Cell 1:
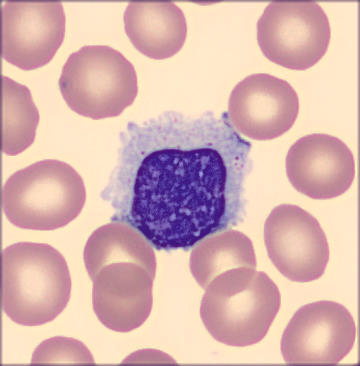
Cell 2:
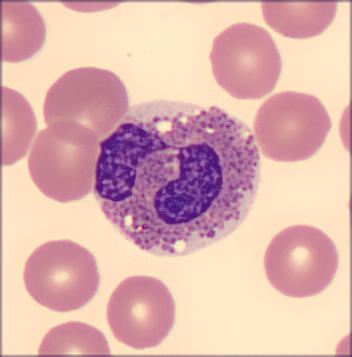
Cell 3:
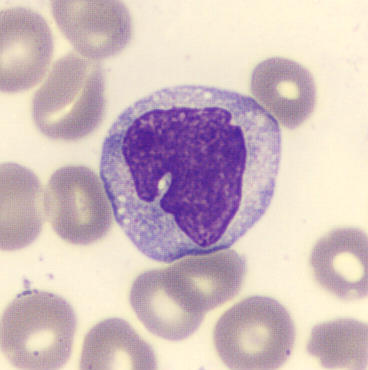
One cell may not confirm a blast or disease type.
Separate pictures from peripheral blood smears.
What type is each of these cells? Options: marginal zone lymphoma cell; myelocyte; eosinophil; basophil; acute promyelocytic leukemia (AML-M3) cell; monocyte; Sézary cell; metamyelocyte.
Cell 1: marginal zone lymphoma cell
Cell 2: eosinophil
Cell 3: monocyte